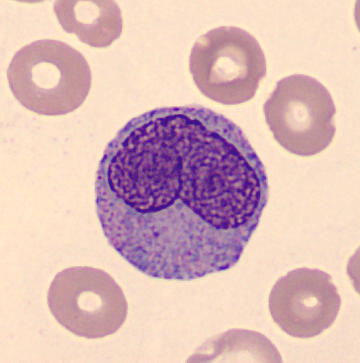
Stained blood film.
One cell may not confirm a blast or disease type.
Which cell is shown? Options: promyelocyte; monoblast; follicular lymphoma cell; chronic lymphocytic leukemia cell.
This is a monoblast.